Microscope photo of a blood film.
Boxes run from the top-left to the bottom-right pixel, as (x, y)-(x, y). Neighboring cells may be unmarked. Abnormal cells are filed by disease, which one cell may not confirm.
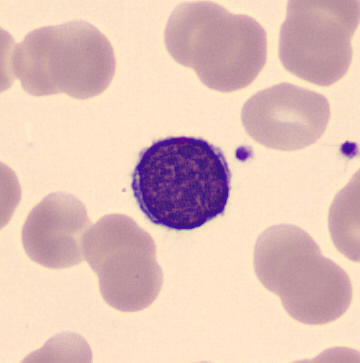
(130, 133)-(231, 232): marginal zone lymphoma cell